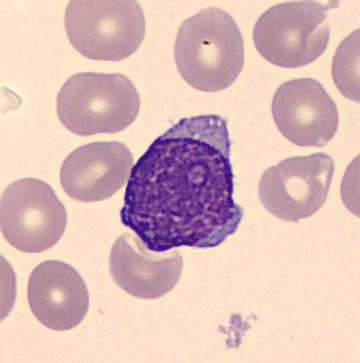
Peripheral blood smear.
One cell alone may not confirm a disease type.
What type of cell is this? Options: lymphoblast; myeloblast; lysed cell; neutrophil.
The cell is a lymphoblast.